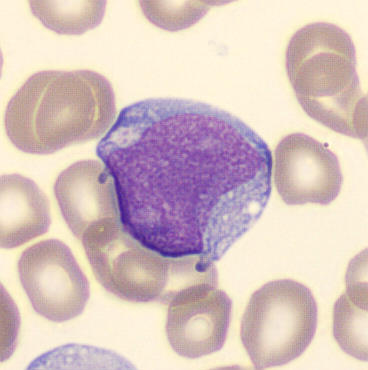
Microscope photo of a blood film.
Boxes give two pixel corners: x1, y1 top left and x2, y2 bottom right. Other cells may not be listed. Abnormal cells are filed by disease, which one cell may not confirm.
Myeloblast: x1=94 y1=92 x2=276 y2=271